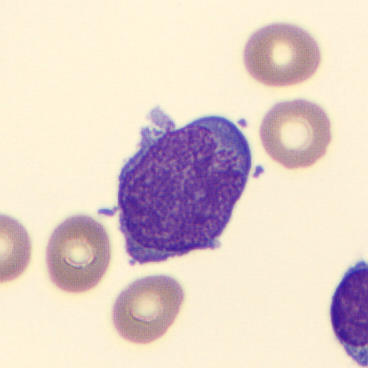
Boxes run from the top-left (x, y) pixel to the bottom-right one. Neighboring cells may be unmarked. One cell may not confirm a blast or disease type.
Microscope photo of a blood film.
Acute promyelocytic leukemia (AML-M3) cell: (112, 109) to (253, 265)